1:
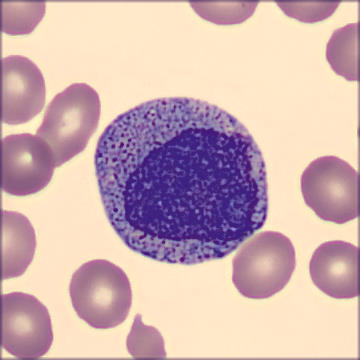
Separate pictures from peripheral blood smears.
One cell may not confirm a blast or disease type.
Acute promyelocytic leukemia (AML-M3) cell.
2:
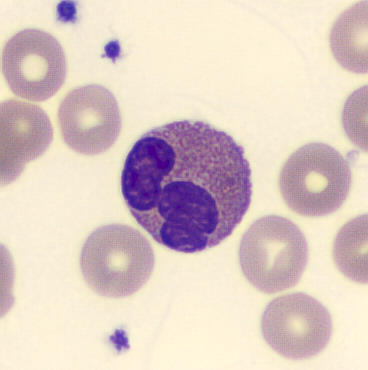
Eosinophil.
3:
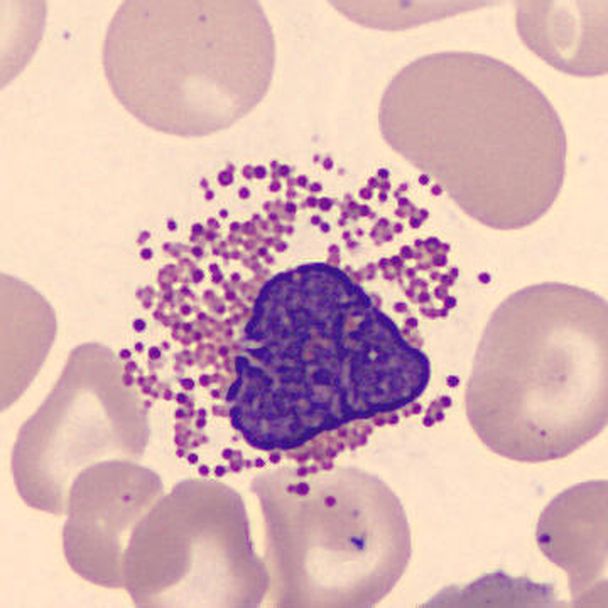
Eosinophil.
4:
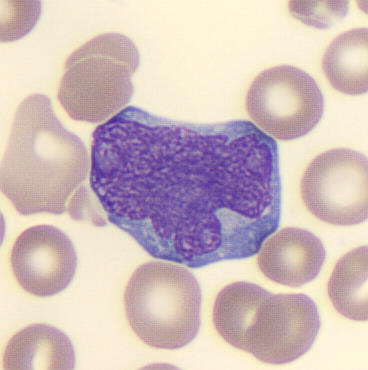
Undifferentiated blast.